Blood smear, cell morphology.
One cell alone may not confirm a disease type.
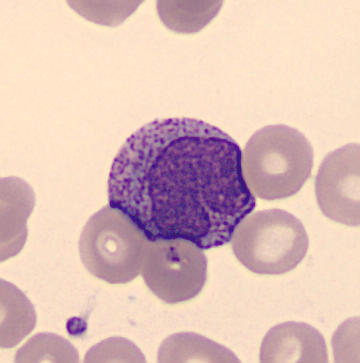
Metamyelocyte.